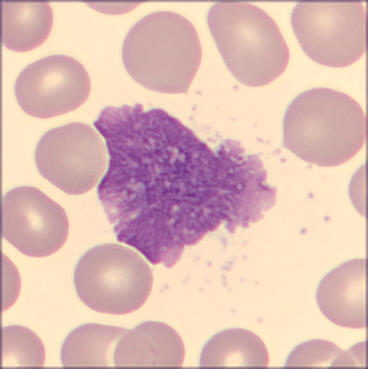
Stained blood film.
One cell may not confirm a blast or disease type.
The cell is a lysed cell.